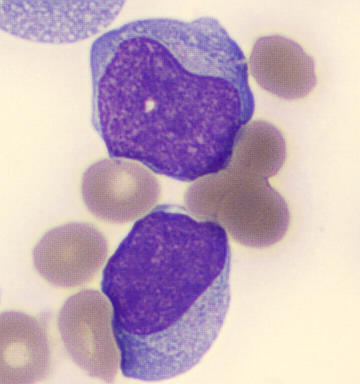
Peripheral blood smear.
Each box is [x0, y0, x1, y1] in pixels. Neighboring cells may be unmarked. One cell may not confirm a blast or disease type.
[86, 15, 257, 183]: myeloblast
[99, 202, 236, 382]: myeloblast